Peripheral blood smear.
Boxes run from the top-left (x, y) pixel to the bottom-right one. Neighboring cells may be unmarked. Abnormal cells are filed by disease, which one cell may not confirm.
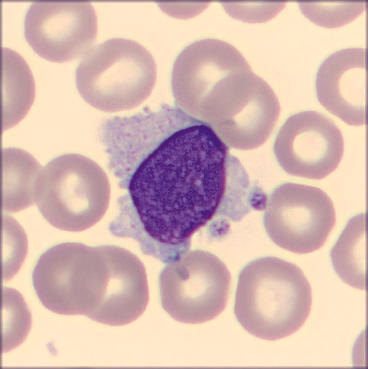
(98, 104) to (247, 261): large granular lymphocyte